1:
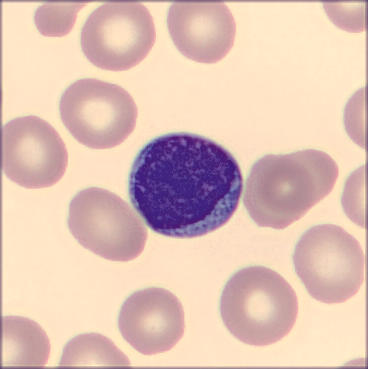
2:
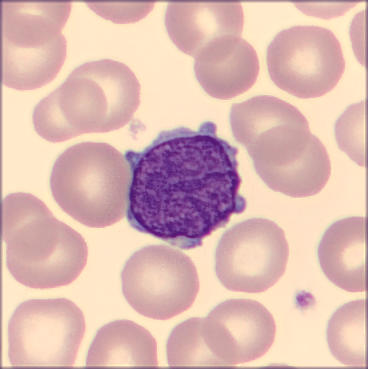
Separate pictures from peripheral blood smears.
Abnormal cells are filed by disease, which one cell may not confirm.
1: chronic lymphocytic leukemia cell
2: Sézary cell